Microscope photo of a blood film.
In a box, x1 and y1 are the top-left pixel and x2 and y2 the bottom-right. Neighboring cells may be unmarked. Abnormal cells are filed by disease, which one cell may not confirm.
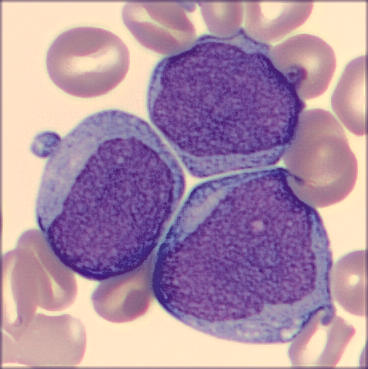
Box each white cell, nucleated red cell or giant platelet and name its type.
Monoblast: x1=32 y1=108 x2=185 y2=282
Monoblast: x1=145 y1=32 x2=304 y2=181
Monoblast: x1=151 y1=170 x2=331 y2=347
3 cells are marked: monoblast (3).